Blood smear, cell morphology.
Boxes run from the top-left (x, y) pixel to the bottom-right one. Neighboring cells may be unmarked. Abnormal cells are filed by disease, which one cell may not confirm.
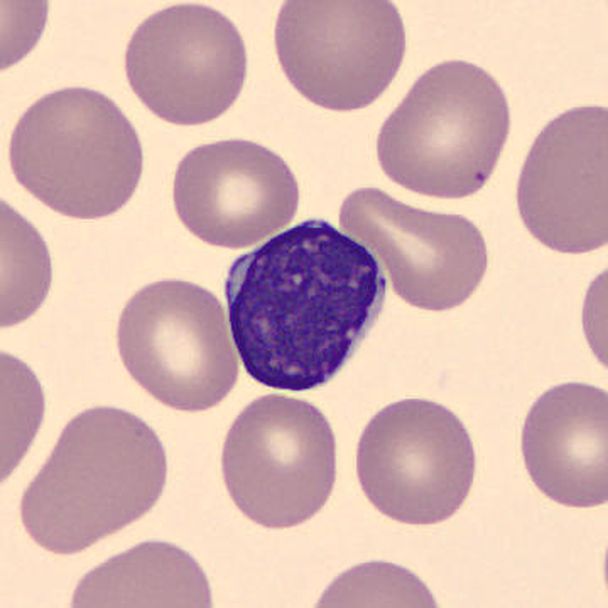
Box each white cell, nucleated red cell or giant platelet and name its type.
Chronic lymphocytic leukemia cell: (221, 216) to (385, 392)